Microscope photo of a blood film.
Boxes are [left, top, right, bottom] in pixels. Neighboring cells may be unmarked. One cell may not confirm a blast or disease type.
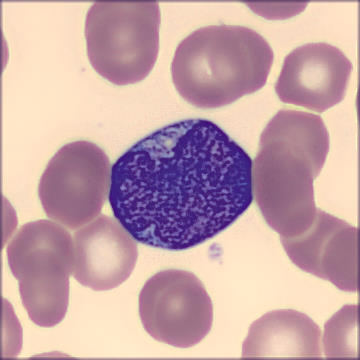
[107, 116, 255, 253]: myeloblast